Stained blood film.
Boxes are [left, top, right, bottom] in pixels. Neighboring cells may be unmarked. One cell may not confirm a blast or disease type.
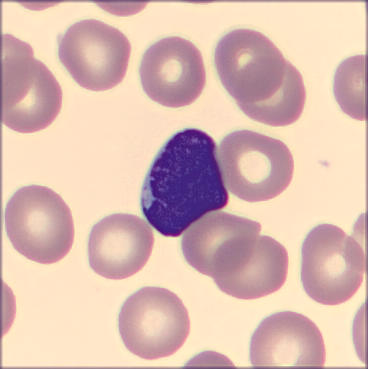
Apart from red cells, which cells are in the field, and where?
Follicular lymphoma cell: [137, 124, 226, 237]